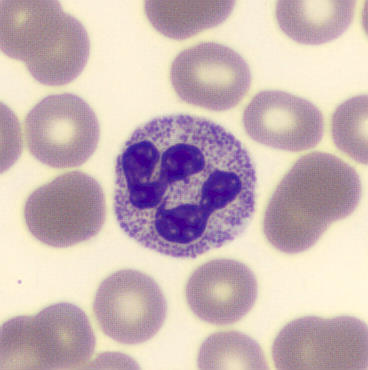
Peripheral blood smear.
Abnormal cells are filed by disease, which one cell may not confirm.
The cell is a neutrophil.